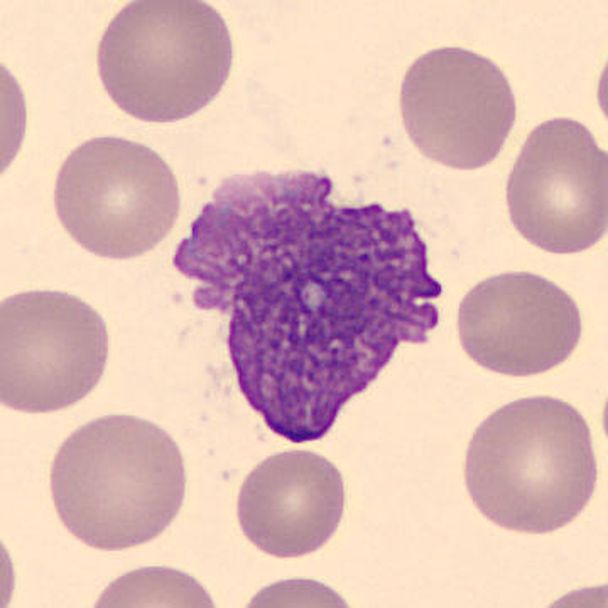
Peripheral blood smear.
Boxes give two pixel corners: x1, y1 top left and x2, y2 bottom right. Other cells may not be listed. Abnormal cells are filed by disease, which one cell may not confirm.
x1=173 y1=167 x2=441 y2=444: lysed cell